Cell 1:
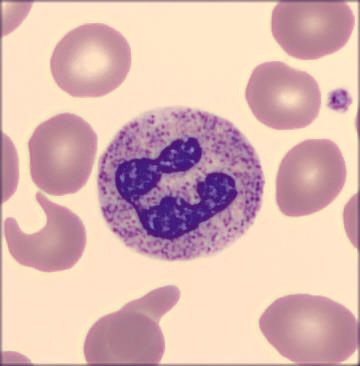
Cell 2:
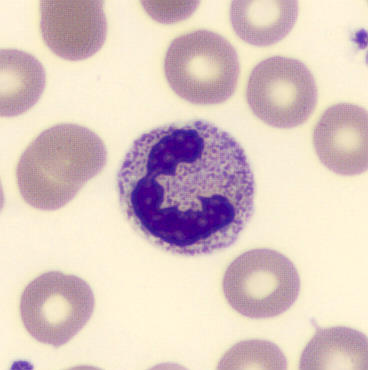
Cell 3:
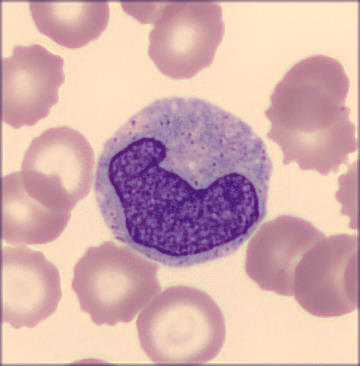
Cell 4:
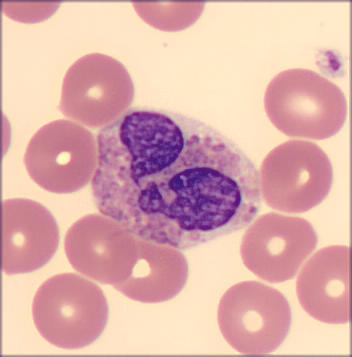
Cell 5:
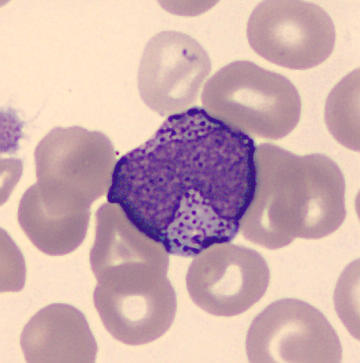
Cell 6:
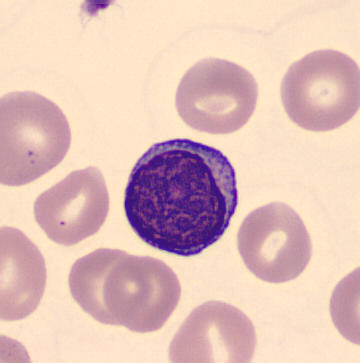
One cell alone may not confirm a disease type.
Stained blood films; one typed cell per picture, not always from one patient.
Cell 1: neutrophil
Cell 2: neutrophil
Cell 3: monocyte
Cell 4: eosinophil
Cell 5: promyelocyte
Cell 6: marginal zone lymphoma cell